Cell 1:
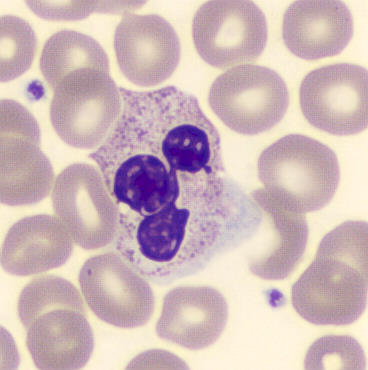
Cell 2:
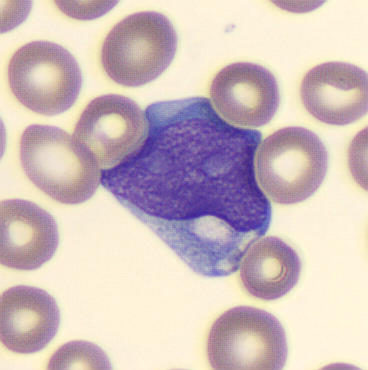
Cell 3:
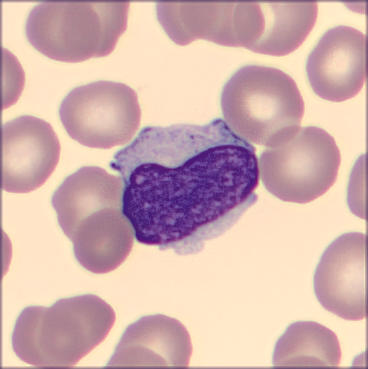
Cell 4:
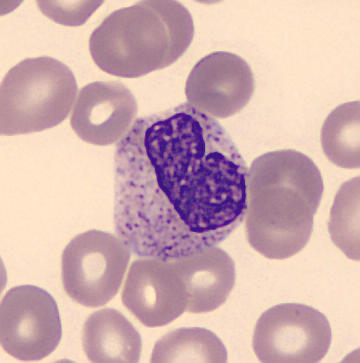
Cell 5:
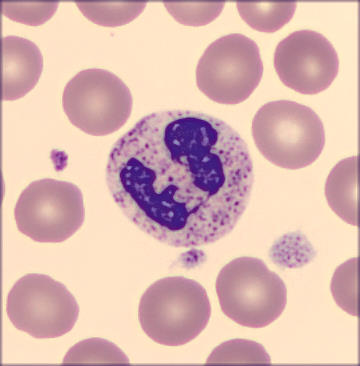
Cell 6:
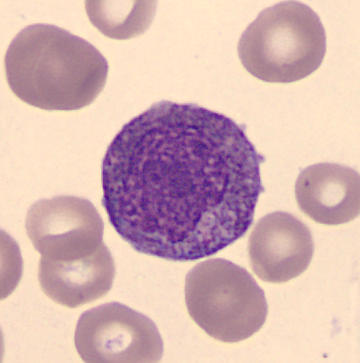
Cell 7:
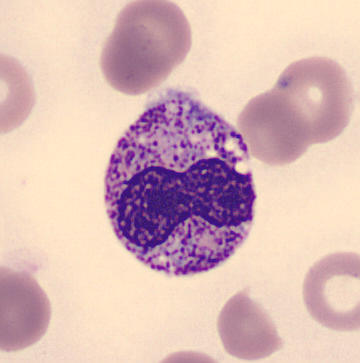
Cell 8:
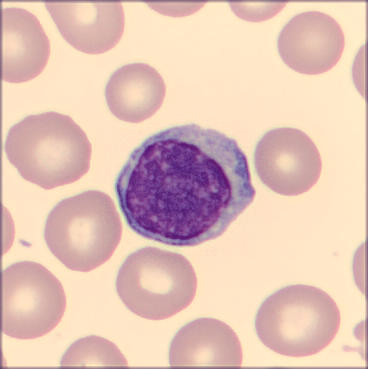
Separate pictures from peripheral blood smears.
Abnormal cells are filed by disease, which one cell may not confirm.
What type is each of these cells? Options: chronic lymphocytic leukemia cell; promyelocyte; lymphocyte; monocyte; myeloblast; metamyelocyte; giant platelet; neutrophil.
Cell 1: neutrophil
Cell 2: myeloblast
Cell 3: lymphocyte
Cell 4: metamyelocyte
Cell 5: neutrophil
Cell 6: promyelocyte
Cell 7: metamyelocyte
Cell 8: lymphocyte